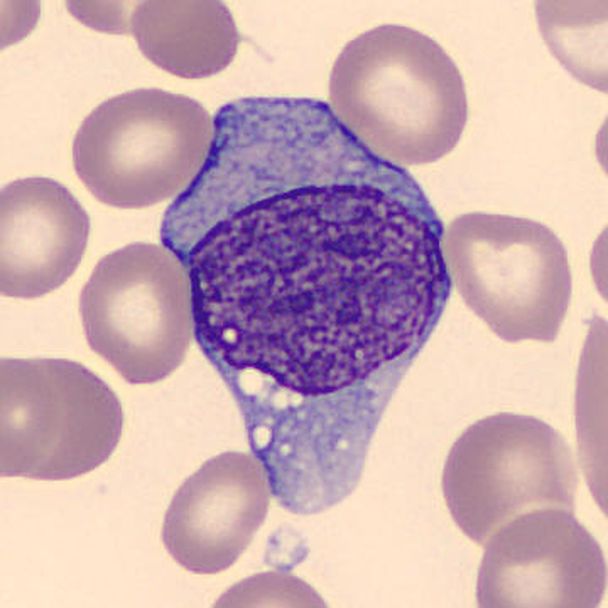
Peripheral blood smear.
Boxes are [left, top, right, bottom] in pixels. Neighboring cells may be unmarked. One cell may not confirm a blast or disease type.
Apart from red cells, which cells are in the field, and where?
Monoblast: [162, 94, 450, 513]